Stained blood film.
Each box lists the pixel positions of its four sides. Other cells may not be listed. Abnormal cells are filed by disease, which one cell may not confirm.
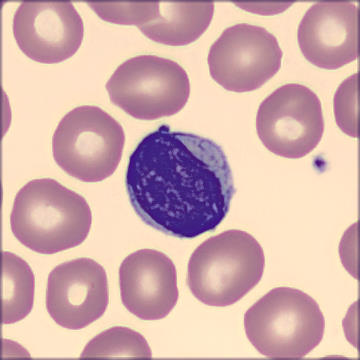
left=124, top=124, right=236, bottom=239: chronic lymphocytic leukemia cell